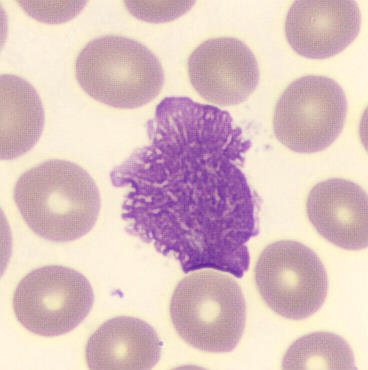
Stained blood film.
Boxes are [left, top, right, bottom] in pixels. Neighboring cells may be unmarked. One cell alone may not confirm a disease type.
[109, 96, 264, 279]: lysed cell